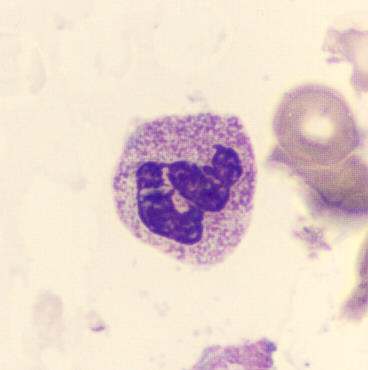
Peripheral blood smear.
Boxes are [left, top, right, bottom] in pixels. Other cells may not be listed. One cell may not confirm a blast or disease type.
Neutrophil: [109, 108, 258, 270]